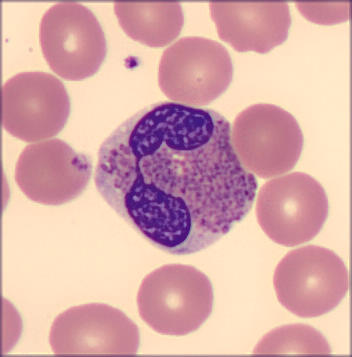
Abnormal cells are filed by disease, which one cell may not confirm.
Microscope photo of a blood film.
The cell is an eosinophil.